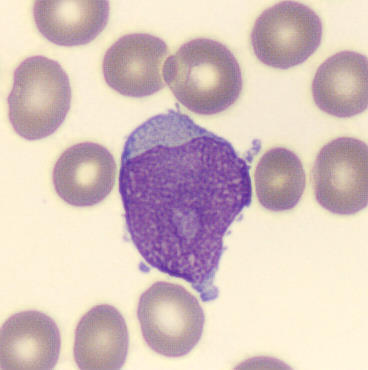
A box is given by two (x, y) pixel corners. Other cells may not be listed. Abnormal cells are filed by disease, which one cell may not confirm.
Blood smear, cell morphology.
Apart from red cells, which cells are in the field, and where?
Undifferentiated blast: (113, 105)-(254, 302)